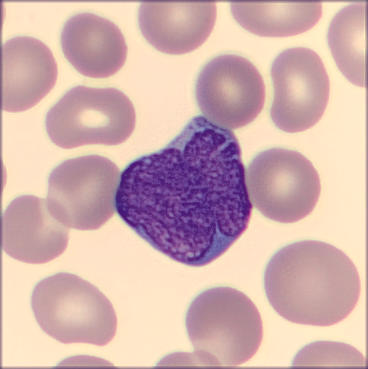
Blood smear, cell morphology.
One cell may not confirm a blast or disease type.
This is an undifferentiated blast.